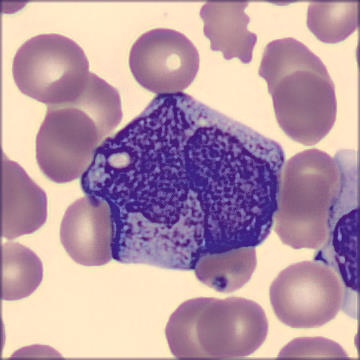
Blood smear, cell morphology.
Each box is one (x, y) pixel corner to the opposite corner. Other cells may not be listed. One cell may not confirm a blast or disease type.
Acute promyelocytic leukemia (AML-M3) cell: (82, 88) to (284, 287)